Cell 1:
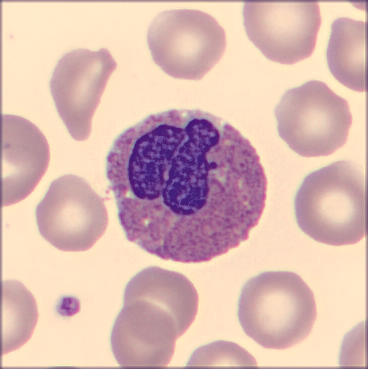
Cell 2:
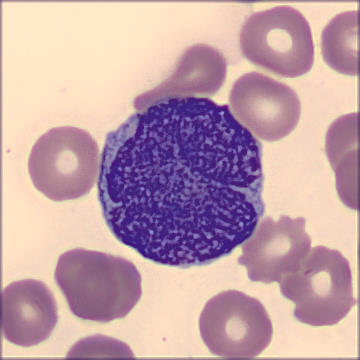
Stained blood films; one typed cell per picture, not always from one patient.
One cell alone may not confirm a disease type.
Cell 1: eosinophil
Cell 2: acute promyelocytic leukemia (AML-M3) cell